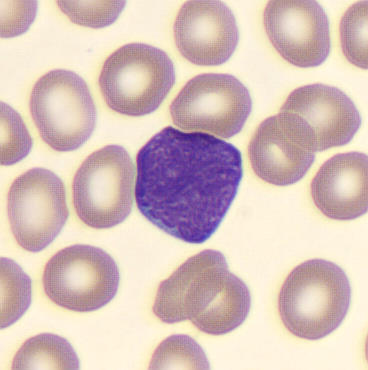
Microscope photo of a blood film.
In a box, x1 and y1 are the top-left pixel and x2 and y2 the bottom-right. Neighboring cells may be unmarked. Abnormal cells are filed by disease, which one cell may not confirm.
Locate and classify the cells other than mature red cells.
Lymphoblast: x1=131 y1=123 x2=246 y2=245